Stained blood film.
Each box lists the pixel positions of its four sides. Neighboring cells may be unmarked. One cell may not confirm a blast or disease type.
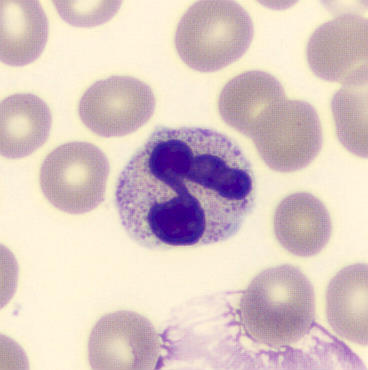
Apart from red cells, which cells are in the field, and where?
Neutrophil: left=112, top=122, right=258, bottom=252